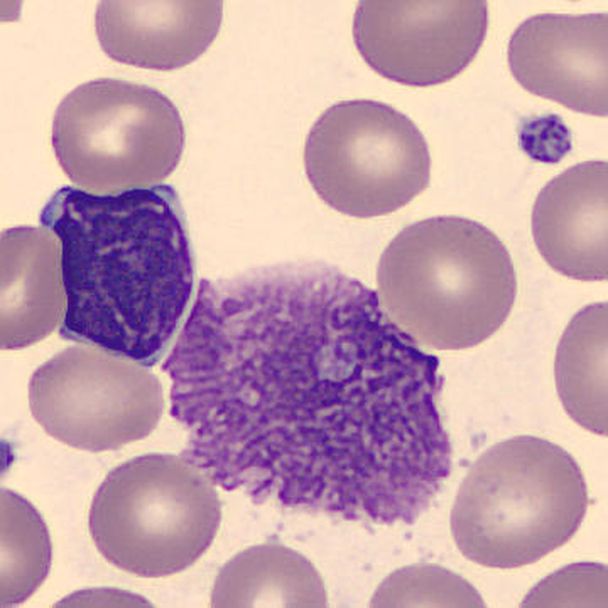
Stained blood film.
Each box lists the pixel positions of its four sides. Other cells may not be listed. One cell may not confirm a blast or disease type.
left=164, top=258, right=449, bottom=526: lysed cell